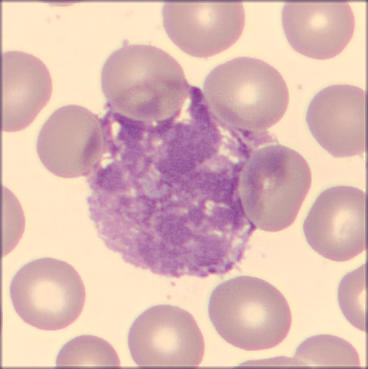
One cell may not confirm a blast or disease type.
Microscope photo of a blood film.
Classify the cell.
Lysed cell.